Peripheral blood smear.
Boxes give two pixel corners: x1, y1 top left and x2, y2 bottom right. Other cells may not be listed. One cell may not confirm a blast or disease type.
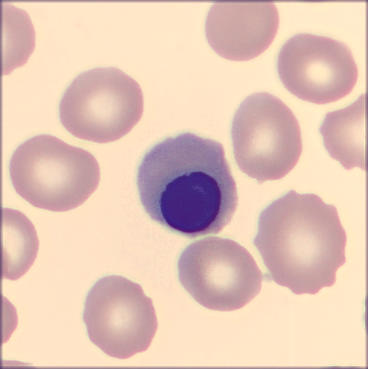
Erythroblast: x1=135 y1=131 x2=237 y2=236